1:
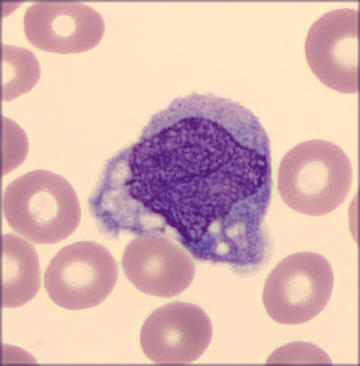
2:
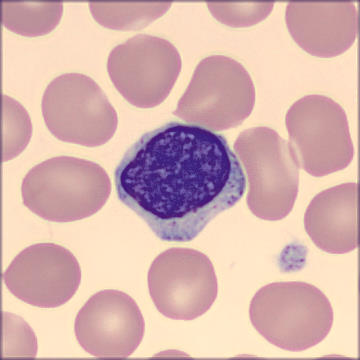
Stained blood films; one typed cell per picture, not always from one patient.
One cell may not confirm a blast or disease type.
1: monocyte
2: large granular lymphocyte